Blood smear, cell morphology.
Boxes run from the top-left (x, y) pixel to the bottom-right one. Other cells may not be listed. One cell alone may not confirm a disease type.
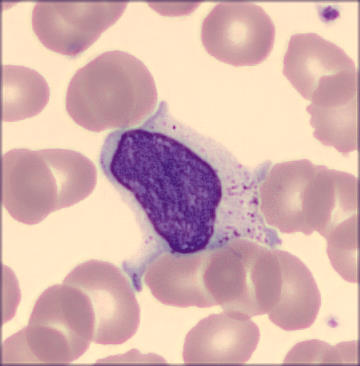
(100, 104) to (250, 255): large granular lymphocyte